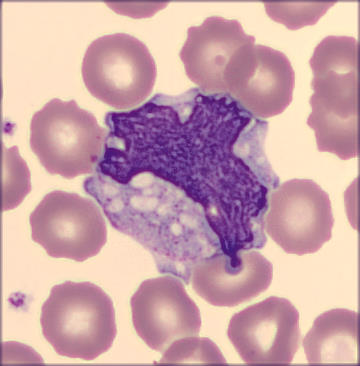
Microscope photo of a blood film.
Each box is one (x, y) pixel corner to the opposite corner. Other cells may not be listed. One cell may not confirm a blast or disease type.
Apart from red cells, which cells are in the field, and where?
Monocyte: (82, 80) to (279, 281)